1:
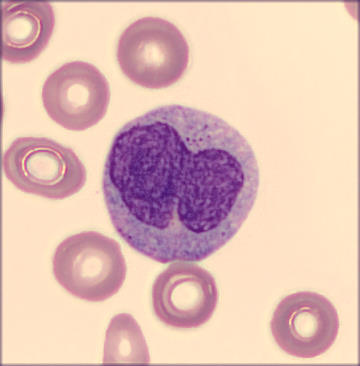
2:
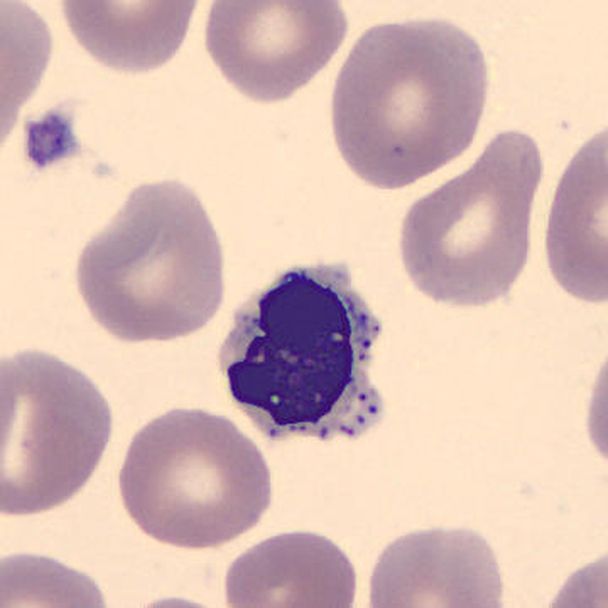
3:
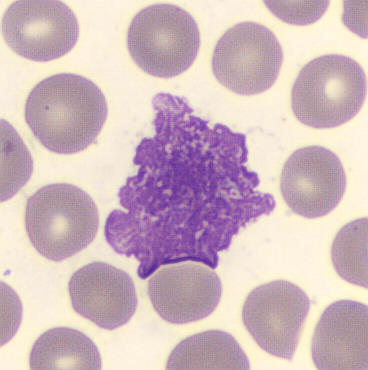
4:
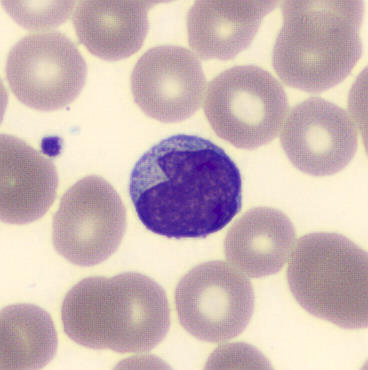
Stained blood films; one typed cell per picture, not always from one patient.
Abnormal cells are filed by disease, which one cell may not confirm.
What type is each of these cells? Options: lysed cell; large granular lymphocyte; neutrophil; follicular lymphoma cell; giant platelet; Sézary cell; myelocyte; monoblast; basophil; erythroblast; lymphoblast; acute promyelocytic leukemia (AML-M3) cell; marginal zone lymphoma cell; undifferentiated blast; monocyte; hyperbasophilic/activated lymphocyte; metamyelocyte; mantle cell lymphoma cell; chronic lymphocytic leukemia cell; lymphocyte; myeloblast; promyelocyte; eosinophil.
1: monocyte
2: erythroblast
3: lysed cell
4: lymphocyte